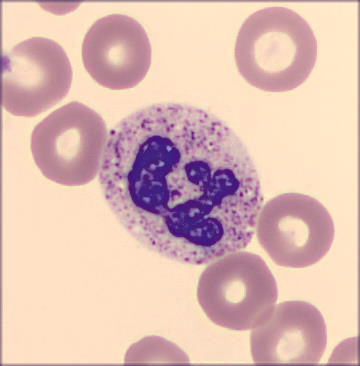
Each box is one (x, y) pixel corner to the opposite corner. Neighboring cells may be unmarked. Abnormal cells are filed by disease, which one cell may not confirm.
Peripheral blood smear.
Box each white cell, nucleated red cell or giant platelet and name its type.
Neutrophil: (97, 101) to (262, 267)